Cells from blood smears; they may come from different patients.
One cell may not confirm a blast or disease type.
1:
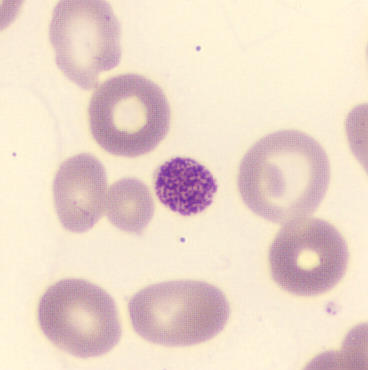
Giant platelet.
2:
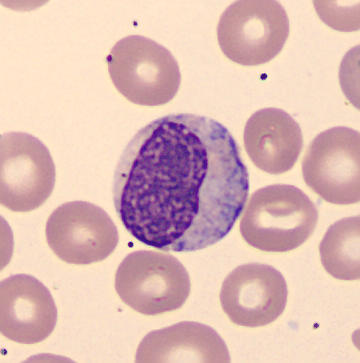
Myelocyte.
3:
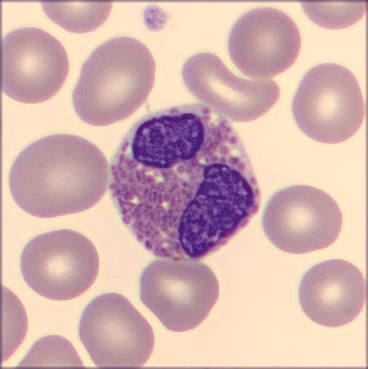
Eosinophil.
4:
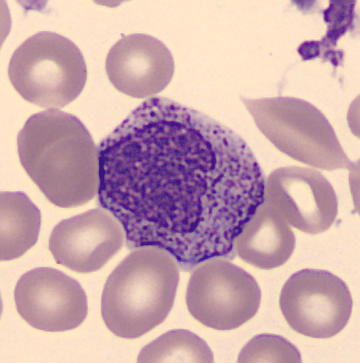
Myelocyte.